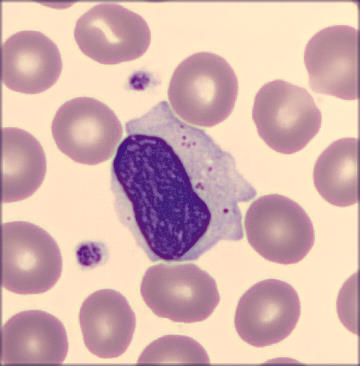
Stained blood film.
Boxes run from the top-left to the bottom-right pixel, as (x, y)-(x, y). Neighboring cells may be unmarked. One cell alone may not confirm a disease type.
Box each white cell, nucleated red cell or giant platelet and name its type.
Large granular lymphocyte: (110, 101)-(253, 264)